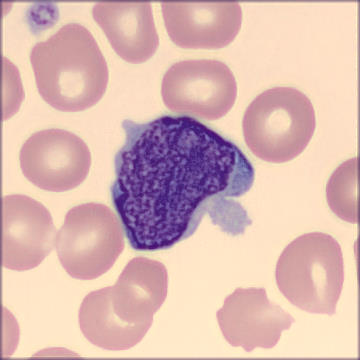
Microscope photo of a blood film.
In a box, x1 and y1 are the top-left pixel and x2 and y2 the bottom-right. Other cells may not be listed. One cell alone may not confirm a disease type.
Undifferentiated blast: x1=109 y1=113 x2=252 y2=252